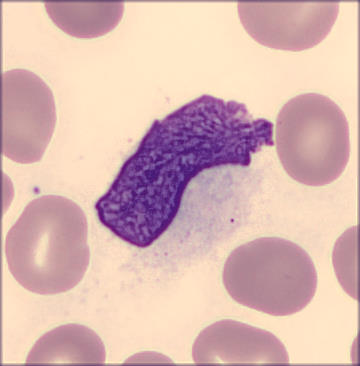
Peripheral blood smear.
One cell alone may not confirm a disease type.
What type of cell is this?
The cell is a lysed cell.